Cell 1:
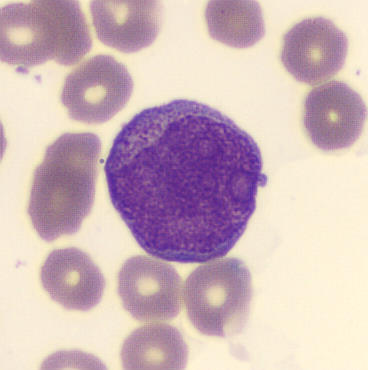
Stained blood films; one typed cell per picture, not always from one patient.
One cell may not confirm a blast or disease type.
Acute promyelocytic leukemia (AML-M3) cell.
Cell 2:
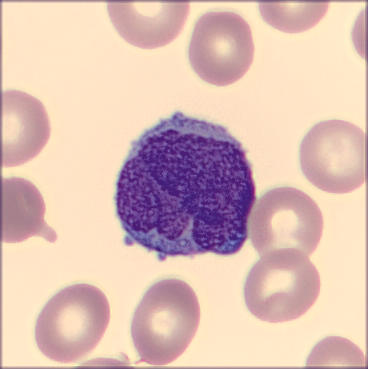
Acute promyelocytic leukemia (AML-M3) cell.